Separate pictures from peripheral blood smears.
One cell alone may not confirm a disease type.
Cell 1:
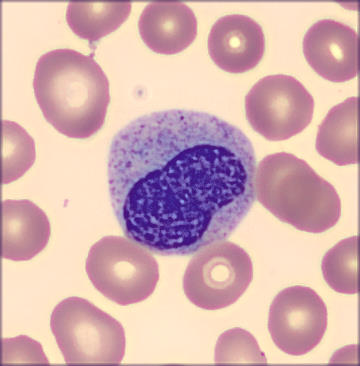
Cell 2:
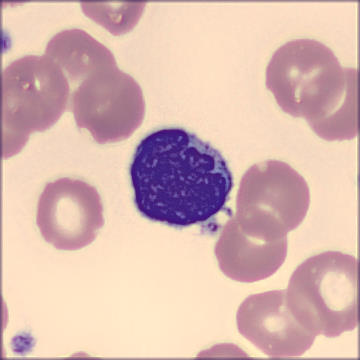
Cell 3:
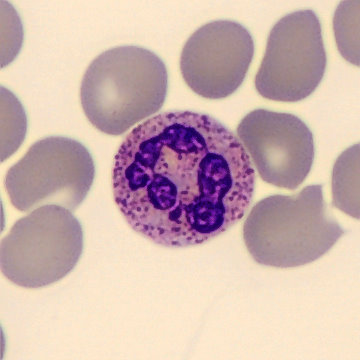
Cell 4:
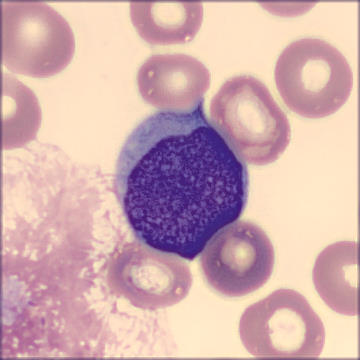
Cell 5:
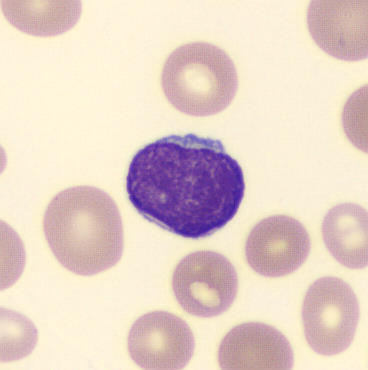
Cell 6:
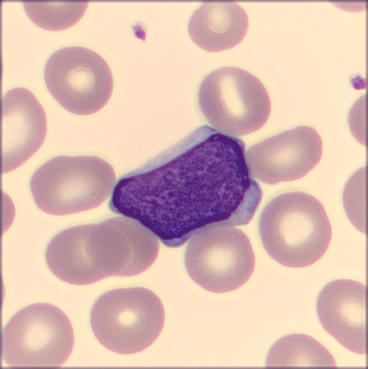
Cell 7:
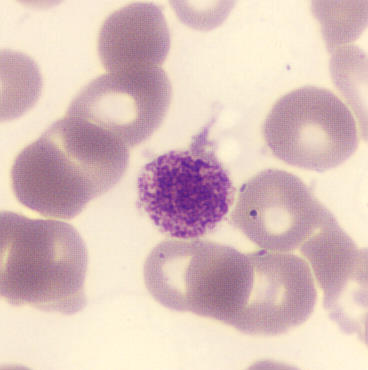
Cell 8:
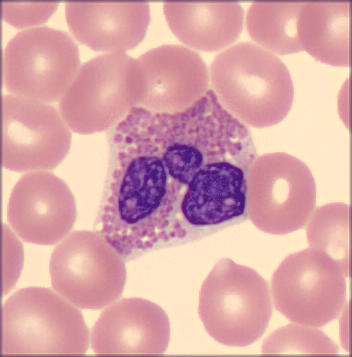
Cell 1: metamyelocyte
Cell 2: large granular lymphocyte
Cell 3: neutrophil
Cell 4: undifferentiated blast
Cell 5: lymphocyte
Cell 6: chronic lymphocytic leukemia cell
Cell 7: giant platelet
Cell 8: eosinophil